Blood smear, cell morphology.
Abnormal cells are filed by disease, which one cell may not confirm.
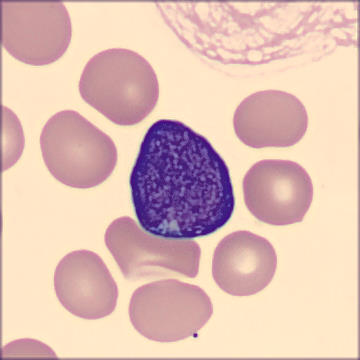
Undifferentiated blast.